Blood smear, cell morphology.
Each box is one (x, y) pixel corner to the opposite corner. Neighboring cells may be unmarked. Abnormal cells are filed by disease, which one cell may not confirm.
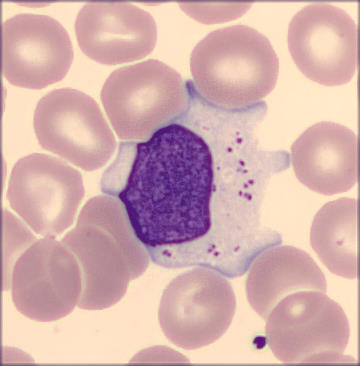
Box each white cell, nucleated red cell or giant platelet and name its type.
Large granular lymphocyte: (120, 100) to (274, 277)